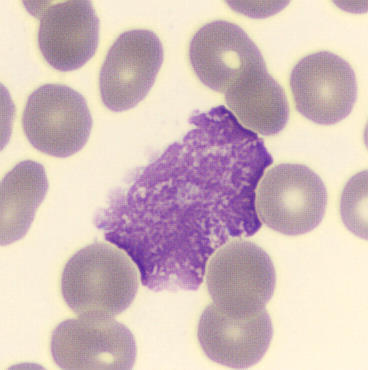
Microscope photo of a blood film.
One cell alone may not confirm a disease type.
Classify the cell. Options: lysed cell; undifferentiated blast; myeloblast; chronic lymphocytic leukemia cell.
Lysed cell.